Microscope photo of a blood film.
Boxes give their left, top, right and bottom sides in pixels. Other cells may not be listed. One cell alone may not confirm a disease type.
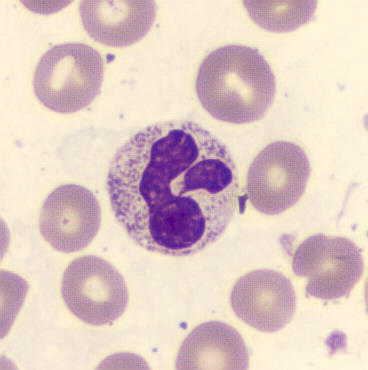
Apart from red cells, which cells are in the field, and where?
Neutrophil: left=105, top=117, right=241, bottom=260